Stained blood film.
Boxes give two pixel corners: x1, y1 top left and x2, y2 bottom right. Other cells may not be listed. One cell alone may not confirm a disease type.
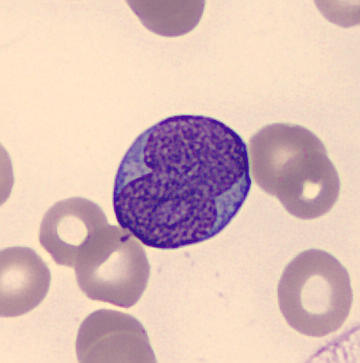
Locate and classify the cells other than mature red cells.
Myeloblast: x1=110 y1=113 x2=253 y2=252